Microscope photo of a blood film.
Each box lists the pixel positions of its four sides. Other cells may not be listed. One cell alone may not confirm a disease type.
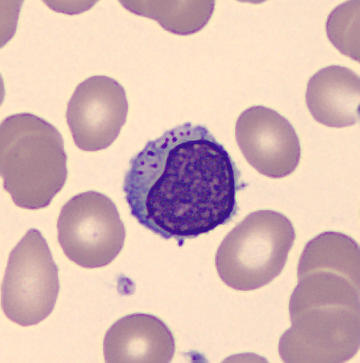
Large granular lymphocyte: left=123, top=121, right=238, bottom=240